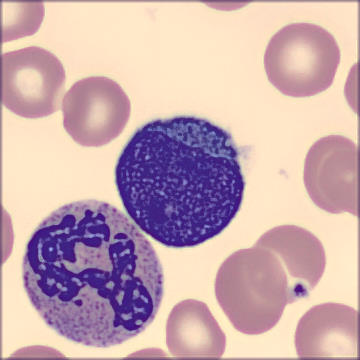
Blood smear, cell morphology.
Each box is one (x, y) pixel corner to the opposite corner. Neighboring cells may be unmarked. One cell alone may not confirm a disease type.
Myeloblast: (112, 113) to (247, 250)